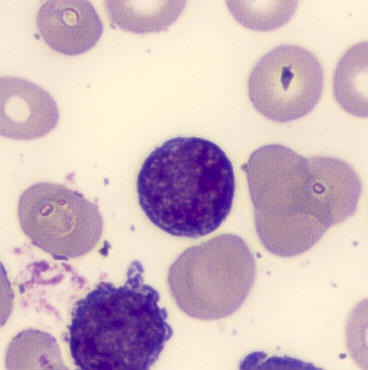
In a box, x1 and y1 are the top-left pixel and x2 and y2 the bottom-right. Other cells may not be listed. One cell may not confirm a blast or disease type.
Blood smear, cell morphology.
x1=64 y1=268 x2=173 y2=370: lymphoblast
x1=133 y1=132 x2=238 y2=240: lymphoblast